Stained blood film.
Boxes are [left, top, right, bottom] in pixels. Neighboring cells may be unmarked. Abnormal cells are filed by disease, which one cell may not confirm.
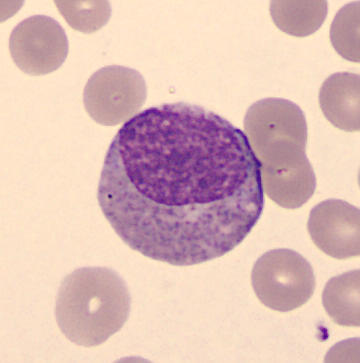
[93, 98, 265, 268]: myelocyte